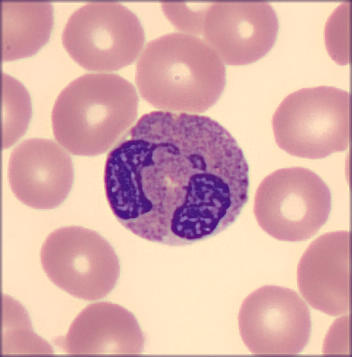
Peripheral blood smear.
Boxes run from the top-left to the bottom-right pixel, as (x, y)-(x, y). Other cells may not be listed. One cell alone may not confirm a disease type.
(101, 109)-(251, 249): eosinophil